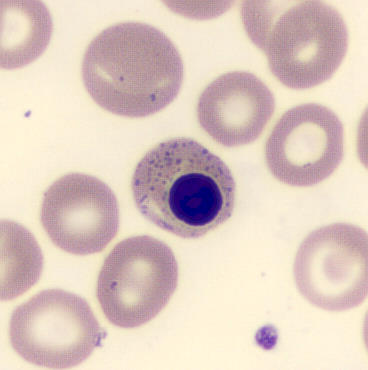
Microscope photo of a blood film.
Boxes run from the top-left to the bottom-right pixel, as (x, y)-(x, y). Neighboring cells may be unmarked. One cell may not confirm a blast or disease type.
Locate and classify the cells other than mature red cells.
Erythroblast: (131, 136)-(237, 240)